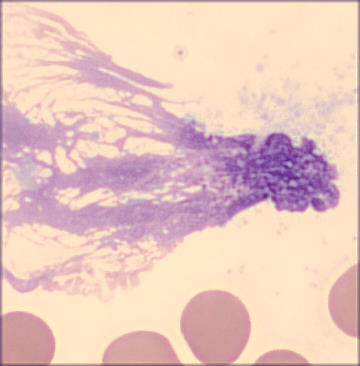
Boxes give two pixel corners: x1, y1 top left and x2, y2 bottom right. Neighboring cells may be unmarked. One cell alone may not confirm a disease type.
Peripheral blood smear.
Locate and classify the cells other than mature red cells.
Lysed cell: x1=9 y1=68 x2=352 y2=234